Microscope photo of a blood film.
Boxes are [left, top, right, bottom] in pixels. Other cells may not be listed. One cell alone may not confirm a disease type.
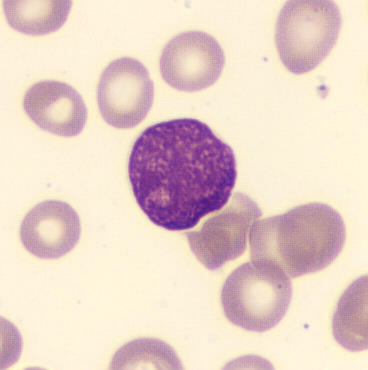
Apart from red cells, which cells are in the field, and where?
Lymphoblast: [125, 115, 238, 231]